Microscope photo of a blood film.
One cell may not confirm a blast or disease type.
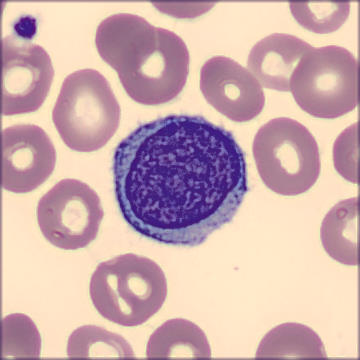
The cell is a mantle cell lymphoma cell.